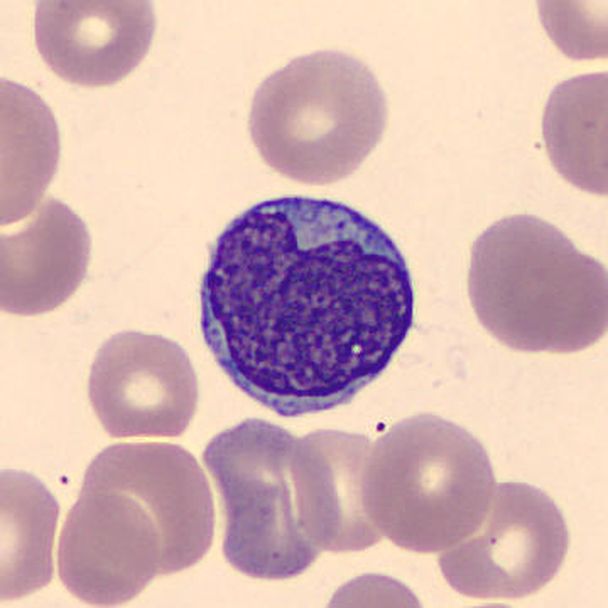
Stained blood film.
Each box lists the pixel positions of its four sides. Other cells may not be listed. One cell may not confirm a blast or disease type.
left=196, top=192, right=421, bottom=420: lymphocyte